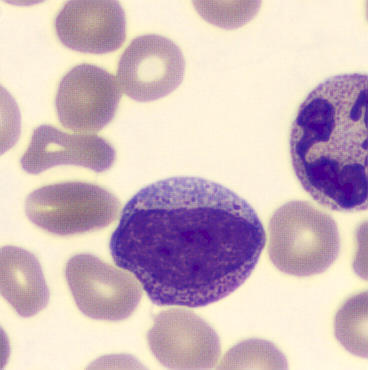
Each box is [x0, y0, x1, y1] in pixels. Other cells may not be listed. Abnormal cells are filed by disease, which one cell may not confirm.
Blood smear, cell morphology.
Myelocyte: [109, 171, 269, 310]